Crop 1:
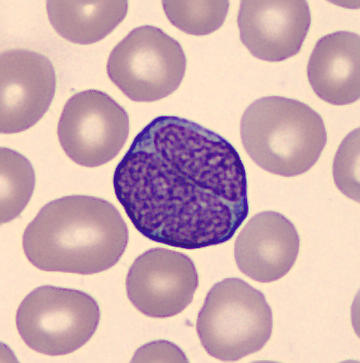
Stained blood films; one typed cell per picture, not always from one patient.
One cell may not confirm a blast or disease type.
Lymphoblast.
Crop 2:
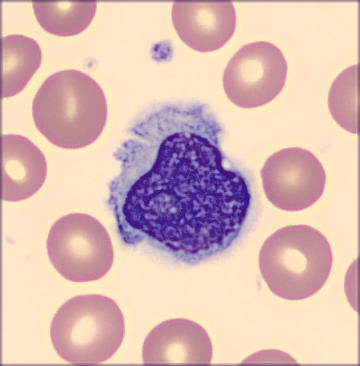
Marginal zone lymphoma cell.
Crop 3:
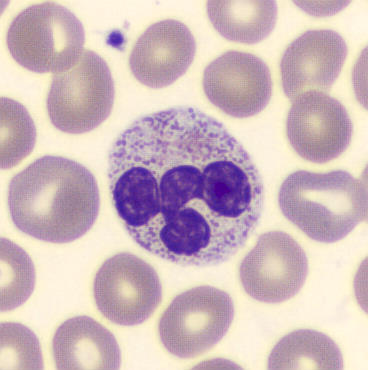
Neutrophil.
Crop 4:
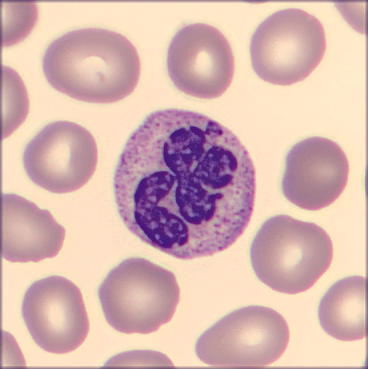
Neutrophil.
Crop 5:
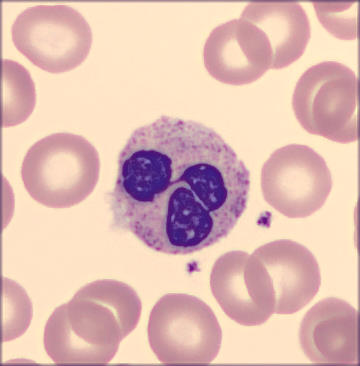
Neutrophil.
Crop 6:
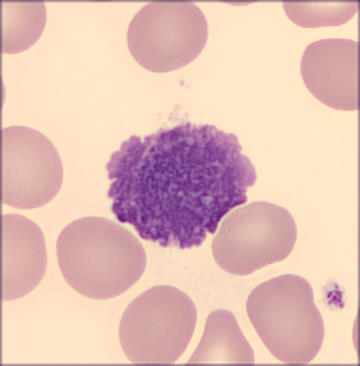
Lysed cell.